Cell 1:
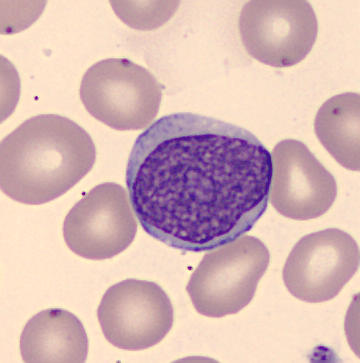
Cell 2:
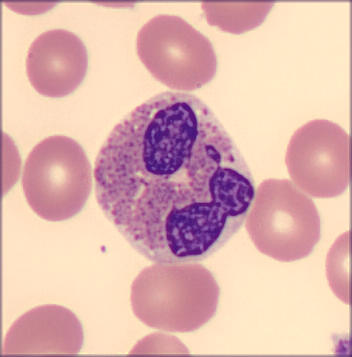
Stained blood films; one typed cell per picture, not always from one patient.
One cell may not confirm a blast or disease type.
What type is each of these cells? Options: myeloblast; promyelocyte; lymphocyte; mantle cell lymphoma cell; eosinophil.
Cell 1: mantle cell lymphoma cell
Cell 2: eosinophil